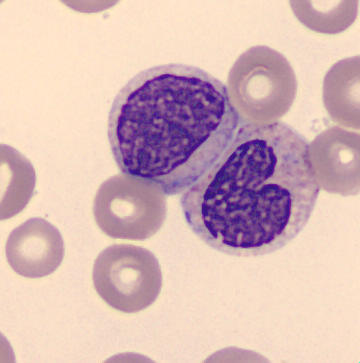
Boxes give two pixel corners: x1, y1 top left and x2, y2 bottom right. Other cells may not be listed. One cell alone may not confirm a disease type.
Blood smear, cell morphology.
Metamyelocyte: x1=179 y1=119 x2=319 y2=258